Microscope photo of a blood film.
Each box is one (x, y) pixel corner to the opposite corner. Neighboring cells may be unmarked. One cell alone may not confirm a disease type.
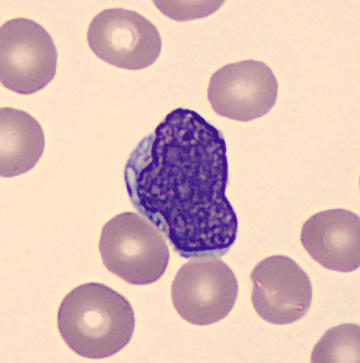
Lymphoblast: (122, 105) to (240, 258)